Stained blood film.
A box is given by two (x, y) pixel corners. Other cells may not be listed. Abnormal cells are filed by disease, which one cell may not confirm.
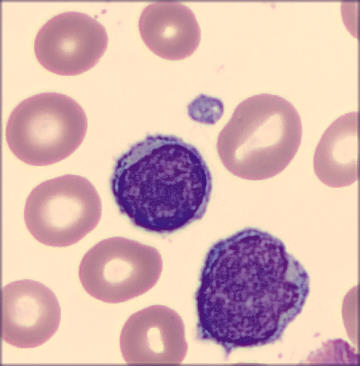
Chronic lymphocytic leukemia cell: (110, 132)-(211, 236)
Chronic lymphocytic leukemia cell: (194, 226)-(310, 354)